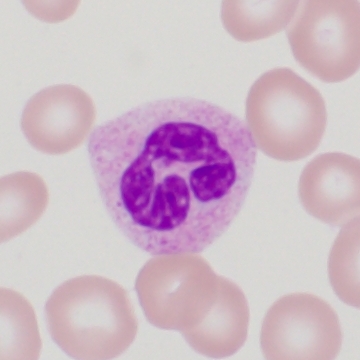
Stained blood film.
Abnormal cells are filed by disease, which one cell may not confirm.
Neutrophil.